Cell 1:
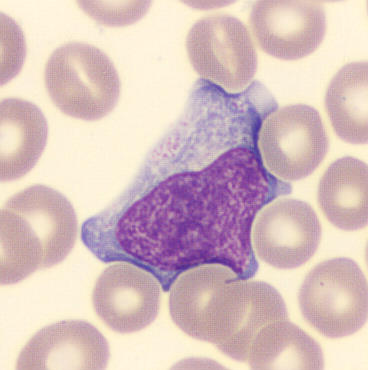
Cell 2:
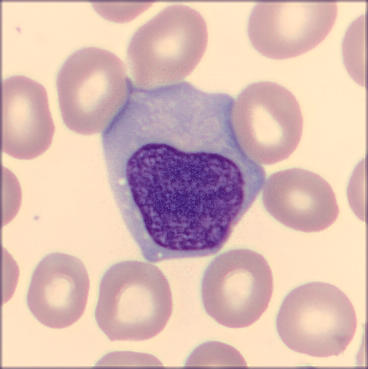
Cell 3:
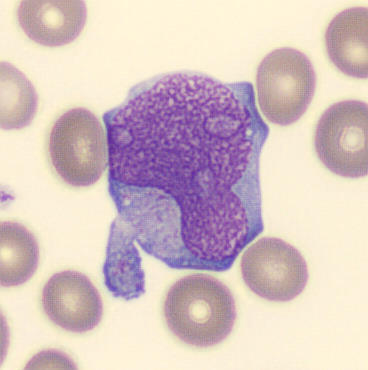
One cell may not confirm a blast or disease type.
Cells from blood smears; they may come from different patients.
Cell 1: hyperbasophilic/activated lymphocyte
Cell 2: hyperbasophilic/activated lymphocyte
Cell 3: myeloblast